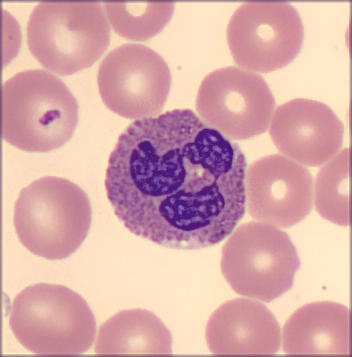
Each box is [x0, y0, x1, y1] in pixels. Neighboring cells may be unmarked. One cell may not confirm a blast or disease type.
Stained blood film.
[104, 107, 249, 253]: eosinophil